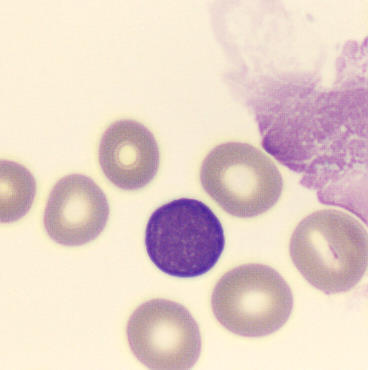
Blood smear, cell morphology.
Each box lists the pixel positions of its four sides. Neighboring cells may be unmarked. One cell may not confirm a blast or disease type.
Follicular lymphoma cell: left=143, top=193, right=225, bottom=278